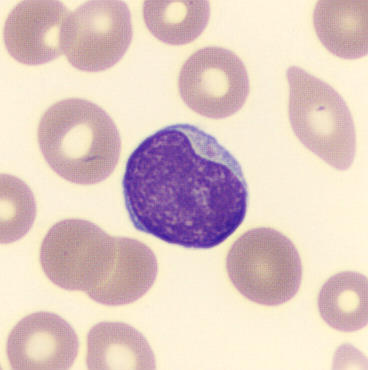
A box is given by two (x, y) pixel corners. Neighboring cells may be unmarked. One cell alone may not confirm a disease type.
Stained blood film.
Lymphocyte: (121, 120)-(251, 251)